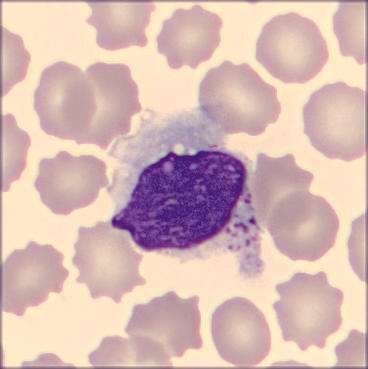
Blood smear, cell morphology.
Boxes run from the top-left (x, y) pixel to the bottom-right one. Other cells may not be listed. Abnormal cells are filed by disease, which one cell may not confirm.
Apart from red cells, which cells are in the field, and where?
Large granular lymphocyte: (106, 110) to (255, 262)